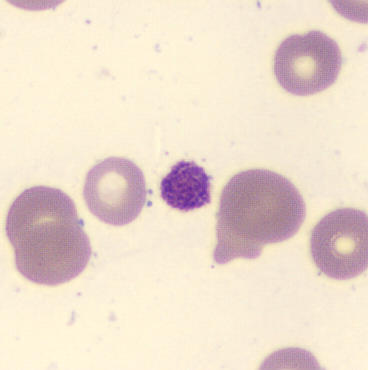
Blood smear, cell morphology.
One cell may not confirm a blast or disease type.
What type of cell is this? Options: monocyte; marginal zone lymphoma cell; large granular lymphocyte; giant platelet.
Giant platelet.